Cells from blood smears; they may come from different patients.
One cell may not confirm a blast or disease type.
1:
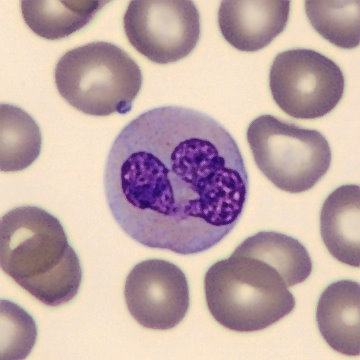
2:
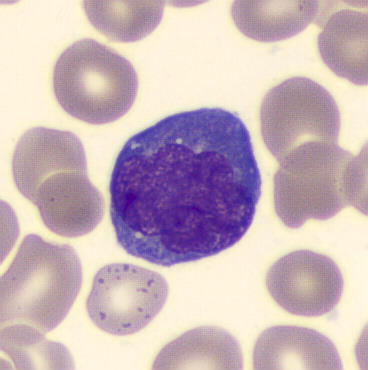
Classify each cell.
1: neutrophil
2: hyperbasophilic/activated lymphocyte